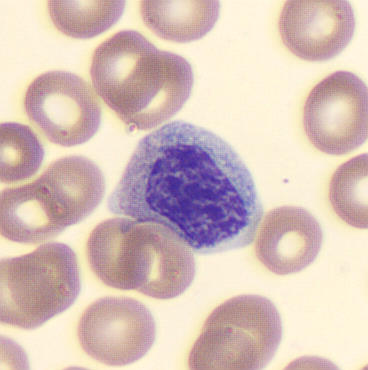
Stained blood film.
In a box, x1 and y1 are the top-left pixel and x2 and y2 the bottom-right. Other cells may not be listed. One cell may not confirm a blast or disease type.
x1=109 y1=117 x2=266 y2=259: myelocyte